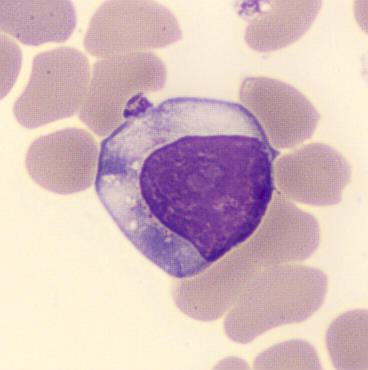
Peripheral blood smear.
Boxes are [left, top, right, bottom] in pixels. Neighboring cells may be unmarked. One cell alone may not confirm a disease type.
Hyperbasophilic/activated lymphocyte: [96, 97, 274, 281]